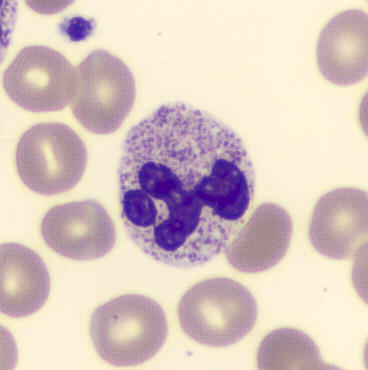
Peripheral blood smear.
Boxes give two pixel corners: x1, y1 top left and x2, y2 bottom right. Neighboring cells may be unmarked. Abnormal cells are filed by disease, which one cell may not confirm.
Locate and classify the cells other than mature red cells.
Neutrophil: x1=114 y1=101 x2=257 y2=270